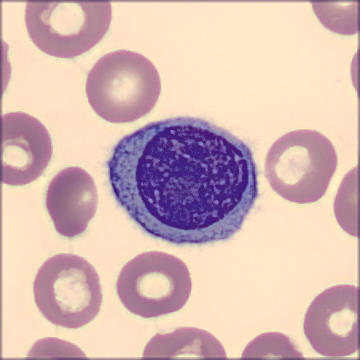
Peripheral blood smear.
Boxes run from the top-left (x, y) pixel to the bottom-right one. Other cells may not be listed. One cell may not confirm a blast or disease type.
(105, 114) to (260, 248): mantle cell lymphoma cell